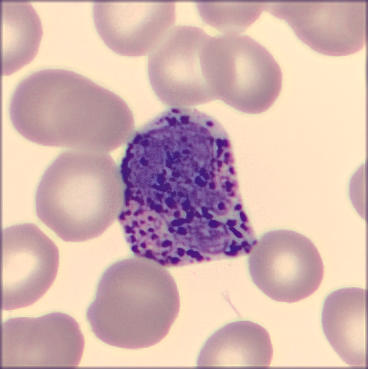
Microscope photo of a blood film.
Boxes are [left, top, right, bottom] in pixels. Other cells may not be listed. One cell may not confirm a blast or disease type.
[114, 107, 253, 267]: basophil